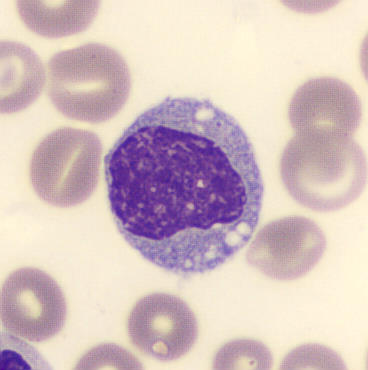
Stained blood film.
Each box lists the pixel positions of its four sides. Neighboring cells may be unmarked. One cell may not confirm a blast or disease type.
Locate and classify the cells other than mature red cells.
Monocyte: left=101, top=94, right=267, bottom=279